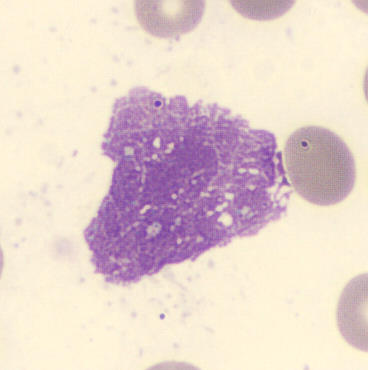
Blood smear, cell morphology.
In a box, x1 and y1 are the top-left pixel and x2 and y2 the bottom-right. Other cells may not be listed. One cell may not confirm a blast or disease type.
Lysed cell: x1=84 y1=85 x2=289 y2=290